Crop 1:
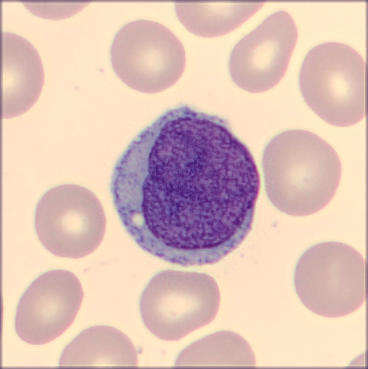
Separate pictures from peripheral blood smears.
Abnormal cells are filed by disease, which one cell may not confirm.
Monoblast.
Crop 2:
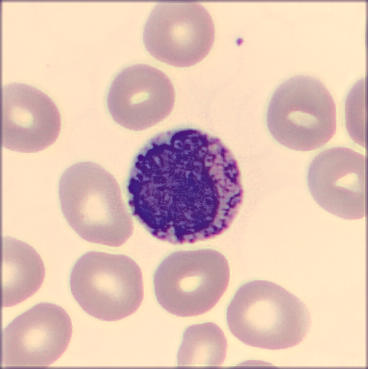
Basophil.
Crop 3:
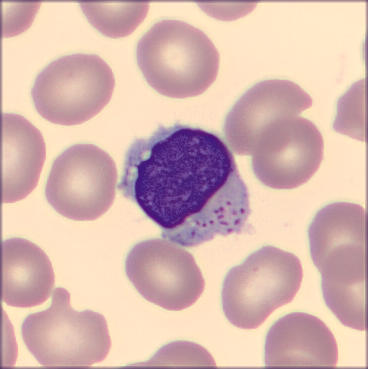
Large granular lymphocyte.
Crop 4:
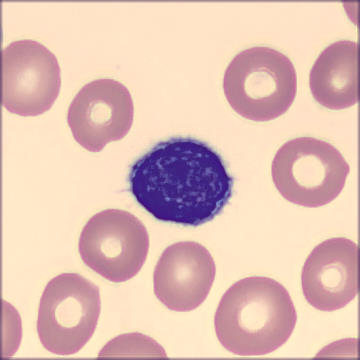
Chronic lymphocytic leukemia cell.
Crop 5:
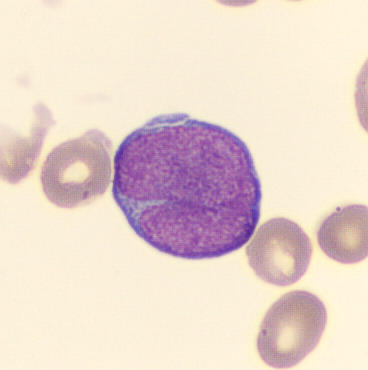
Acute promyelocytic leukemia (AML-M3) cell.
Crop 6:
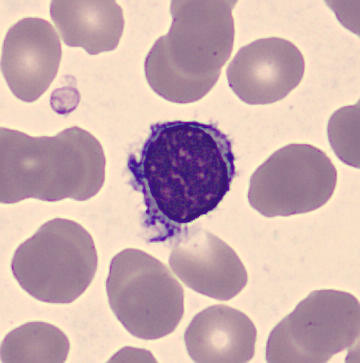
Lymphocyte.